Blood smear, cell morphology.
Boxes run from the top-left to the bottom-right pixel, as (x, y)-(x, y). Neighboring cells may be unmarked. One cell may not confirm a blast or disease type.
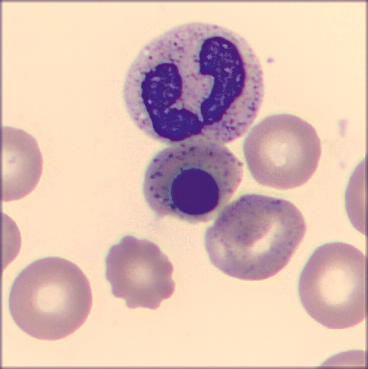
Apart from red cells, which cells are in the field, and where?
Neutrophil: (98, 22)-(282, 138)
Erythroblast: (142, 139)-(241, 222)